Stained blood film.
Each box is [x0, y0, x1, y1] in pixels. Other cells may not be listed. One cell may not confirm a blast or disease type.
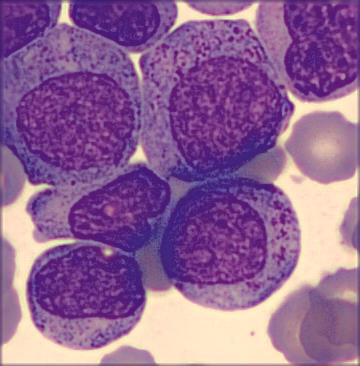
5 cells are marked: promyelocyte (3), metamyelocyte (1) and myelocyte (1).
[0, 40, 134, 170]: promyelocyte
[11, 189, 146, 227]: metamyelocyte
[24, 242, 147, 351]: myelocyte
[137, 22, 291, 166]: promyelocyte
[158, 171, 295, 330]: promyelocyte